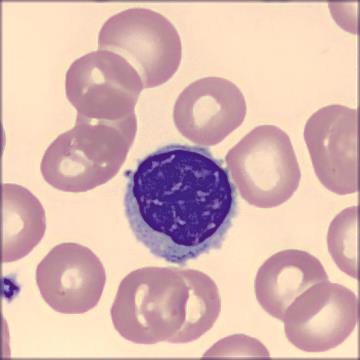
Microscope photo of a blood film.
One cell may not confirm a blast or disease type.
Large granular lymphocyte.